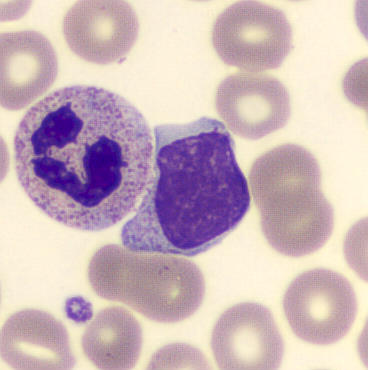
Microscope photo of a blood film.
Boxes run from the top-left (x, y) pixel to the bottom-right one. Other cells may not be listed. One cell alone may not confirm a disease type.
(12, 81) to (154, 234): neutrophil
(123, 114) to (253, 258): lymphocyte